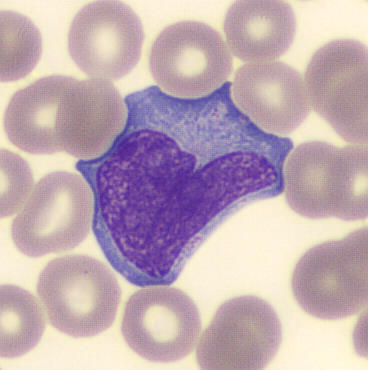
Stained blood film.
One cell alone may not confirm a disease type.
Classified as a hyperbasophilic/activated lymphocyte.